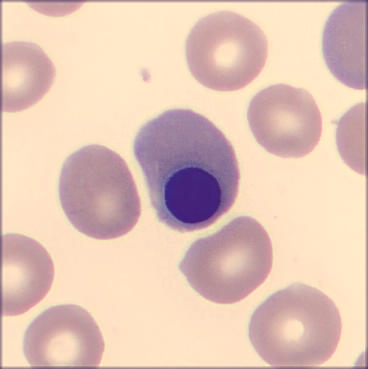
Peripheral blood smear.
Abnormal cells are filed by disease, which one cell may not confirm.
Cell type: erythroblast.